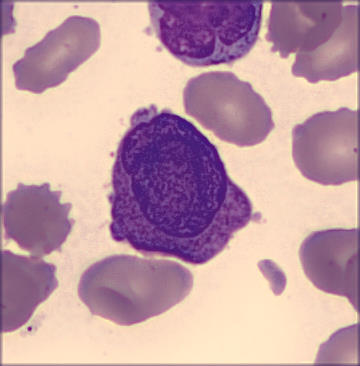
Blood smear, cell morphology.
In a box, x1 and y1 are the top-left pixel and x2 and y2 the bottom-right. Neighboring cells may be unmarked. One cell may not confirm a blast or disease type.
Acute promyelocytic leukemia (AML-M3) cell: x1=104 y1=106 x2=250 y2=266